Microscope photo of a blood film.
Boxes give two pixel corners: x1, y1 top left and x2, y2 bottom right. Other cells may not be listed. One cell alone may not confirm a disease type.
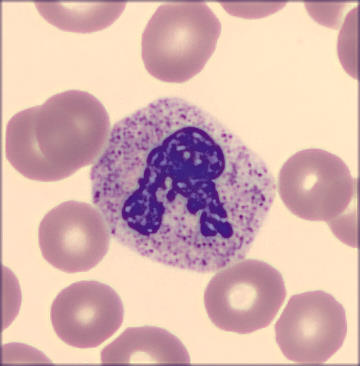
Neutrophil: x1=87 y1=95 x2=274 y2=275